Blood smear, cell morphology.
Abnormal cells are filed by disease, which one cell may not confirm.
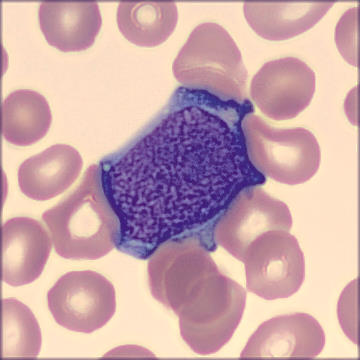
Lymphoblast.